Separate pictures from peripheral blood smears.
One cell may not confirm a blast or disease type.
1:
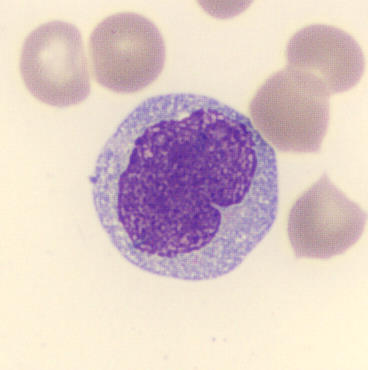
Monocyte.
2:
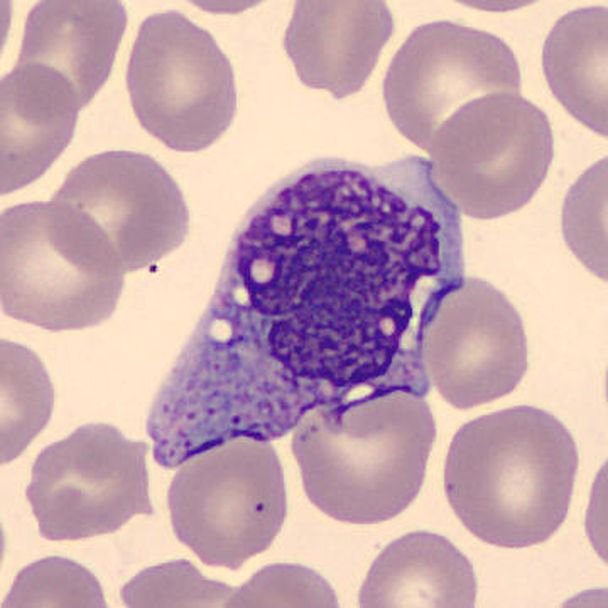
Monocyte.
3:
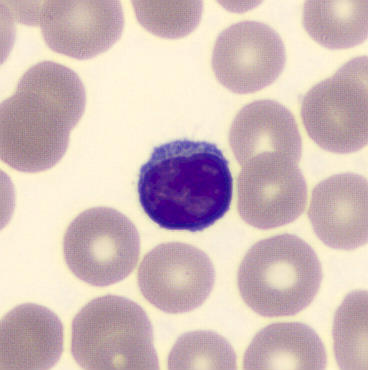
Lymphocyte.